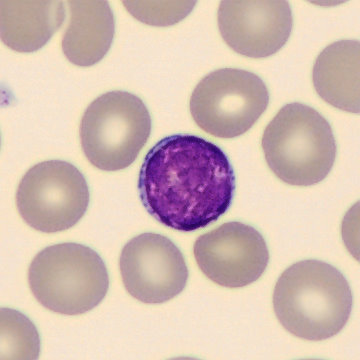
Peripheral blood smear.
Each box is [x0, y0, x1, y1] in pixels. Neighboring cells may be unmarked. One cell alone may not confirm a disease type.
[136, 131, 238, 233]: chronic lymphocytic leukemia cell